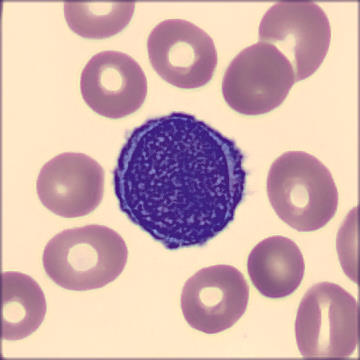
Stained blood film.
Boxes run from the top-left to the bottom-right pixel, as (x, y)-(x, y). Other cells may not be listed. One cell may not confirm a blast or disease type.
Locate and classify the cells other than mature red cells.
Acute promyelocytic leukemia (AML-M3) cell: (111, 110)-(248, 252)